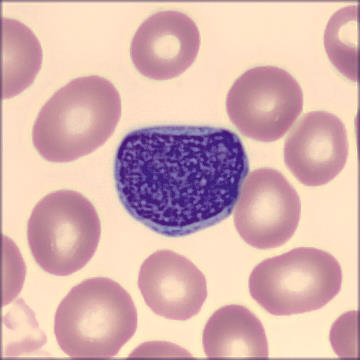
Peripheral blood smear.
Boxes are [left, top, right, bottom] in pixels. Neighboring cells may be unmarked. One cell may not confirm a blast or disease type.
Undifferentiated blast: [112, 120, 249, 238]